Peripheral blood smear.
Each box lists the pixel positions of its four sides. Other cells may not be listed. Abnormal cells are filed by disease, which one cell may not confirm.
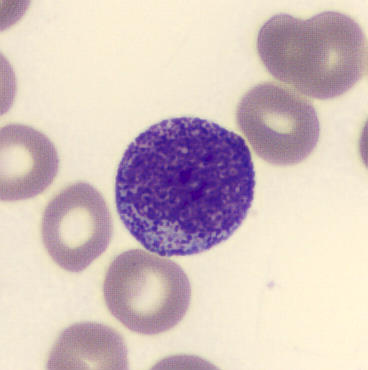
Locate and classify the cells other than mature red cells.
Promyelocyte: left=111, top=114, right=258, bottom=260